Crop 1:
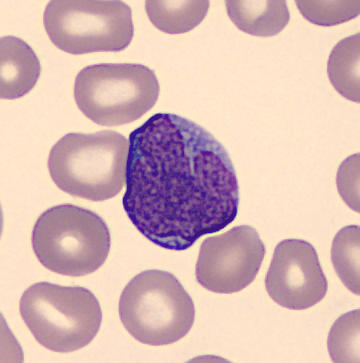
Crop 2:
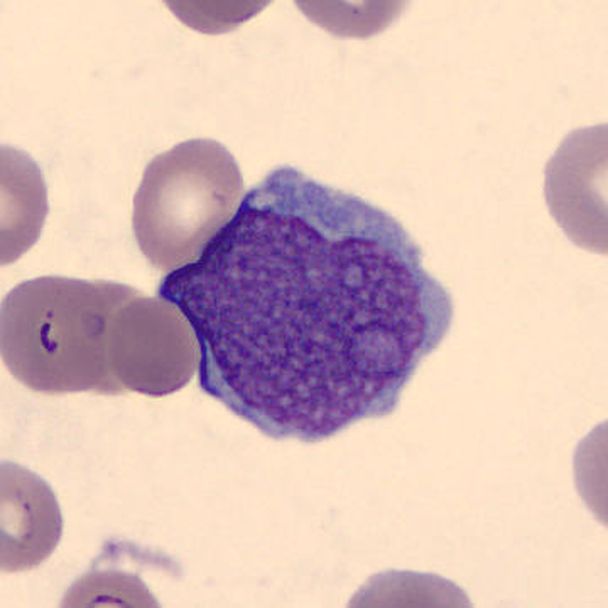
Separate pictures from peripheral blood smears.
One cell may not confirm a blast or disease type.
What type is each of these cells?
Crop 1: lymphoblast
Crop 2: myeloblast